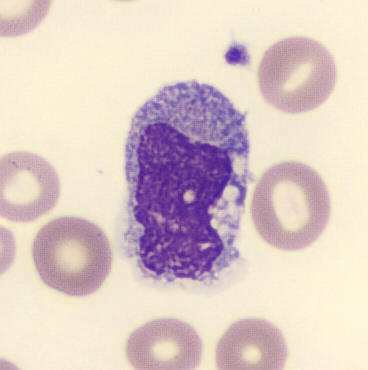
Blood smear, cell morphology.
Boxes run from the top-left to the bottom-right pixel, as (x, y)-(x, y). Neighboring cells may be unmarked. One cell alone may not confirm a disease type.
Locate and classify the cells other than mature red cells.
Monocyte: (115, 78)-(255, 298)